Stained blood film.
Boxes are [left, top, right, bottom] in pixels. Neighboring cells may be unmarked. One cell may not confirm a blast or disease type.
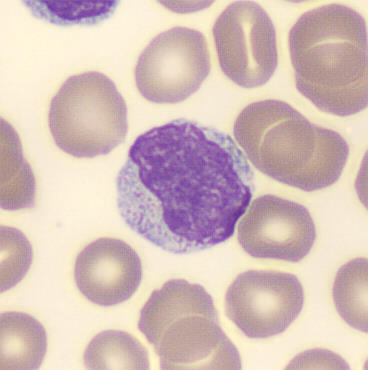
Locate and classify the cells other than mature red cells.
Large granular lymphocyte: [10, 0, 132, 29]
Large granular lymphocyte: [113, 116, 255, 257]